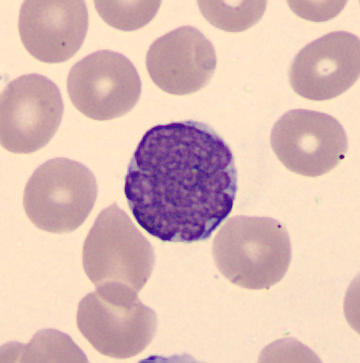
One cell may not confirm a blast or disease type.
Microscope photo of a blood film.
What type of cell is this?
Mantle cell lymphoma cell.